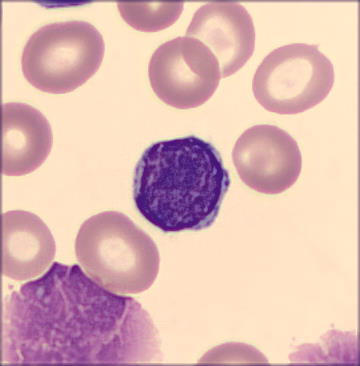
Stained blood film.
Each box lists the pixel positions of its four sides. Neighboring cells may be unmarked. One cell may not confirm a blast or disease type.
Lysed cell: left=7, top=271, right=166, bottom=366
Chronic lymphocytic leukemia cell: left=130, top=133, right=229, bottom=234